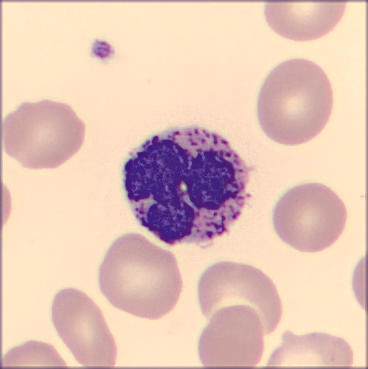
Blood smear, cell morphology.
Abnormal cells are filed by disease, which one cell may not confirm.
This is a basophil.